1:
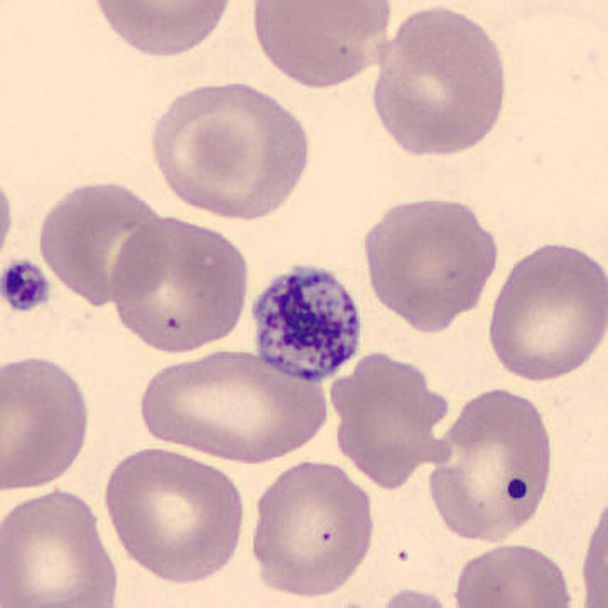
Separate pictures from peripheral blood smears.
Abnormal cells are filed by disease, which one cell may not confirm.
Giant platelet.
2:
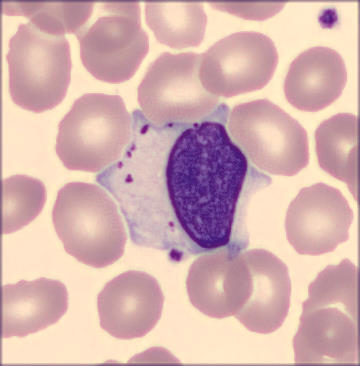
Large granular lymphocyte.